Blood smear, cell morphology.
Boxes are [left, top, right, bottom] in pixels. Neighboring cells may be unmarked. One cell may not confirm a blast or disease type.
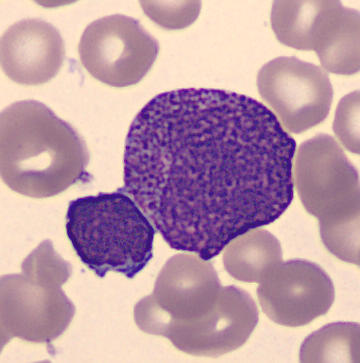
Lymphocyte: [50, 181, 140, 287]
Promyelocyte: [121, 84, 295, 258]